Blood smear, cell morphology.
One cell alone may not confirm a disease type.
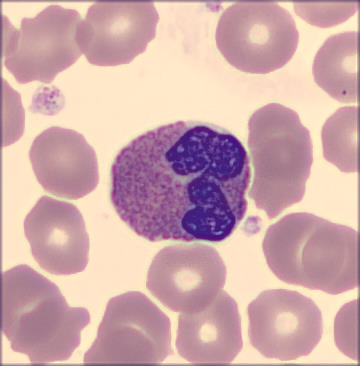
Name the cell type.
Eosinophil.